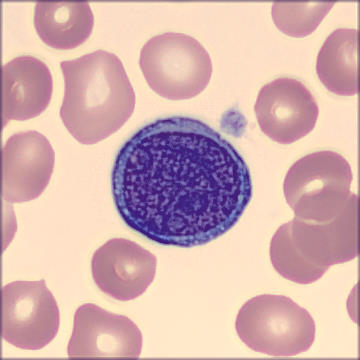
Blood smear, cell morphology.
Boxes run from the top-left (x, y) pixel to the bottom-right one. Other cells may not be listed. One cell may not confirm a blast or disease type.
Lymphoblast: (109, 113) to (254, 251)